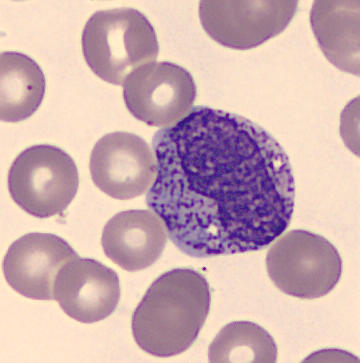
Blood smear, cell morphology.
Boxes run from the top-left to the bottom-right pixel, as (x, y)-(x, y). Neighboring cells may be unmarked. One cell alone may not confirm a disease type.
(142, 105)-(297, 258): metamyelocyte